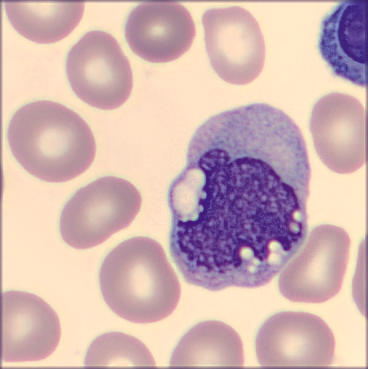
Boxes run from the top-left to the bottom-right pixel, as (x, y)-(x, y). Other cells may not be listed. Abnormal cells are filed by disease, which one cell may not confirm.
Microscope photo of a blood film.
Monocyte: (165, 102)-(313, 292)